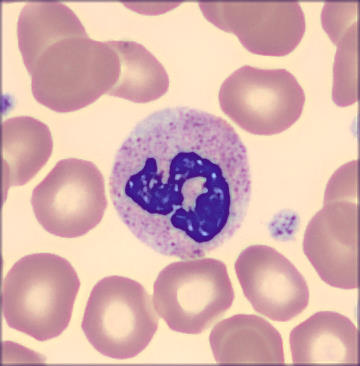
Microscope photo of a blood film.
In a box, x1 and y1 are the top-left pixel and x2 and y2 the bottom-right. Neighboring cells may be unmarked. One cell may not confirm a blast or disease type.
x1=109 y1=103 x2=252 y2=259: neutrophil